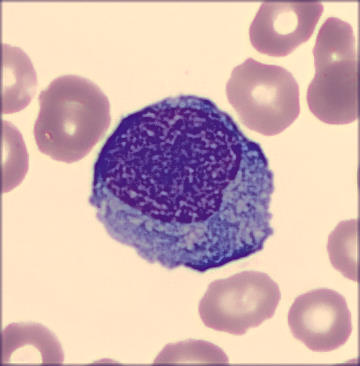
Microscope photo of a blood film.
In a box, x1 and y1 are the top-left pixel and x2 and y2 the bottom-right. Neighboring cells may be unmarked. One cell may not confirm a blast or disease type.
x1=87 y1=91 x2=277 y2=276: hyperbasophilic/activated lymphocyte